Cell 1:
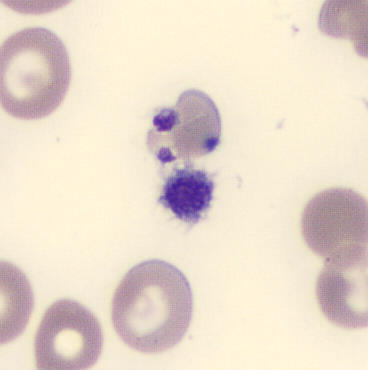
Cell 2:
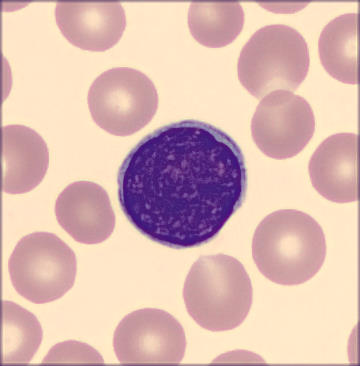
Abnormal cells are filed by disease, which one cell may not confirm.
Stained blood films; one typed cell per picture, not always from one patient.
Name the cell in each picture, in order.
Cell 1: giant platelet
Cell 2: Sézary cell